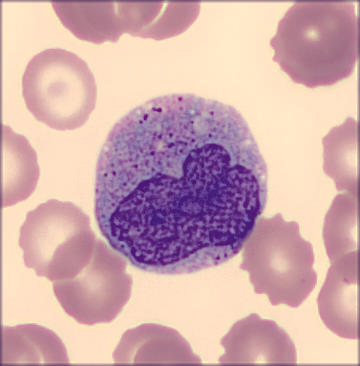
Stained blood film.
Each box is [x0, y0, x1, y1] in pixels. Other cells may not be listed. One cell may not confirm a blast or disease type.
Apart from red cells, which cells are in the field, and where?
Monocyte: [89, 90, 270, 277]